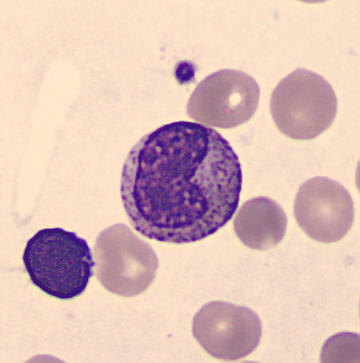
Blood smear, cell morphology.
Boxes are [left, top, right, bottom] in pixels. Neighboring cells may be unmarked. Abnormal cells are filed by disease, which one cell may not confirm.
[118, 119, 243, 245]: metamyelocyte